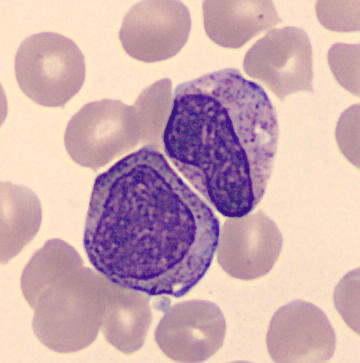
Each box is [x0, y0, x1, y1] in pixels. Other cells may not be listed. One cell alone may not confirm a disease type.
Microscope photo of a blood film.
[83, 147, 219, 300]: myelocyte